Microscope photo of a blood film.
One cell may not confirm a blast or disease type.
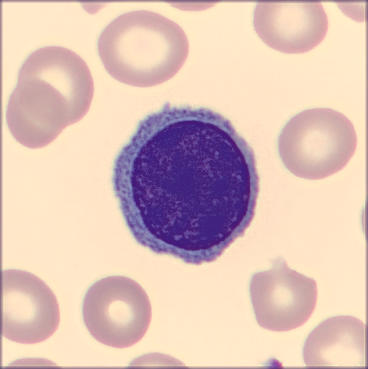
Sézary cell.